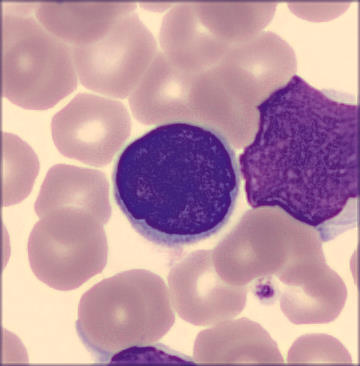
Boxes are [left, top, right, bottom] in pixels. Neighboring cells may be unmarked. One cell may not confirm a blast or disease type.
Peripheral blood smear.
Sézary cell: [111, 120, 240, 249]
Lysed cell: [247, 59, 360, 227]